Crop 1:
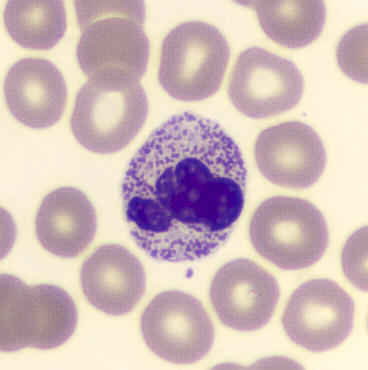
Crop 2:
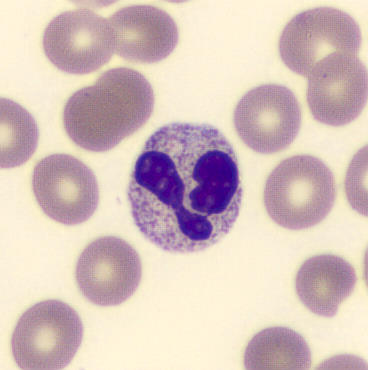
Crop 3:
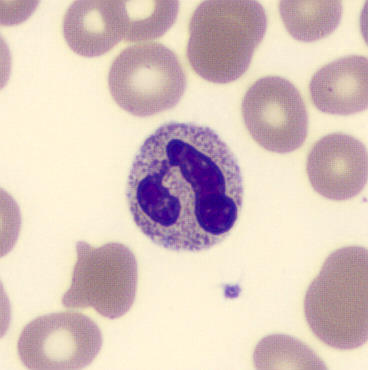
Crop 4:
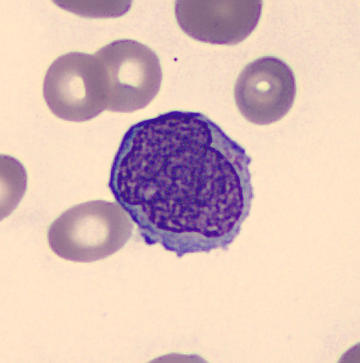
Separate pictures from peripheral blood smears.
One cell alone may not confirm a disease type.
Crop 1: neutrophil
Crop 2: neutrophil
Crop 3: neutrophil
Crop 4: lymphoblast